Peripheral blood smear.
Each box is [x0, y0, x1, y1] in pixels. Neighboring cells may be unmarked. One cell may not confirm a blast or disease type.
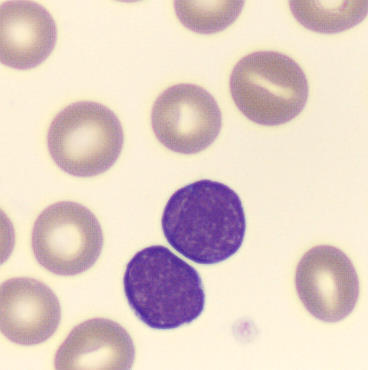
[121, 245, 205, 330]: follicular lymphoma cell
[160, 174, 247, 265]: follicular lymphoma cell